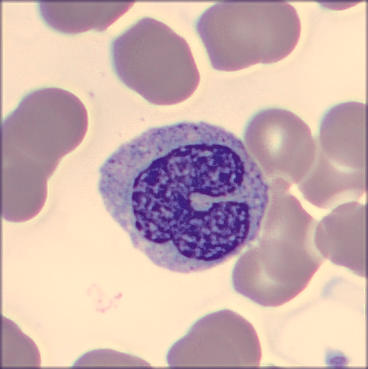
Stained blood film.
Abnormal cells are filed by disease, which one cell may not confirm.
Classified as a monocyte.